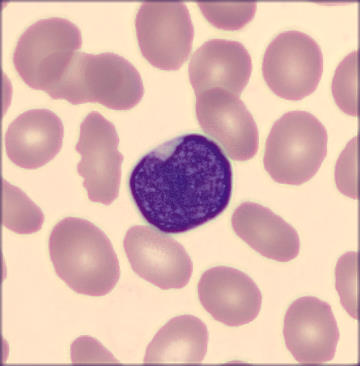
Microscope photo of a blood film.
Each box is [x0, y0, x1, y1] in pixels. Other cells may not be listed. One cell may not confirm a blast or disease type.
Lymphoblast: [126, 132, 233, 235]